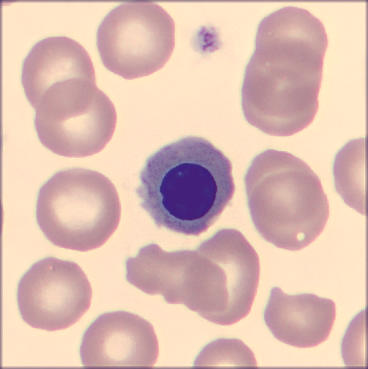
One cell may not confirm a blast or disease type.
Peripheral blood smear.
Erythroblast.